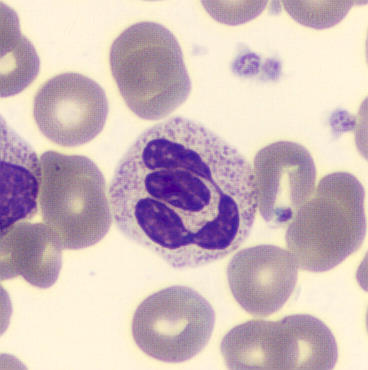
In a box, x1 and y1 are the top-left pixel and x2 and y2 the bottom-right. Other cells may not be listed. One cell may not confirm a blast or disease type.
Peripheral blood smear.
Neutrophil: x1=104 y1=116 x2=258 y2=270